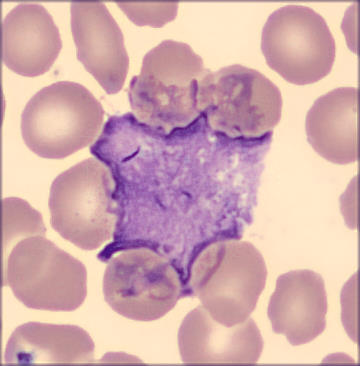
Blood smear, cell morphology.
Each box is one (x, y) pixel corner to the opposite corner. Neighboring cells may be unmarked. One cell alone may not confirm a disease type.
Lysed cell: (91, 63) to (276, 299)